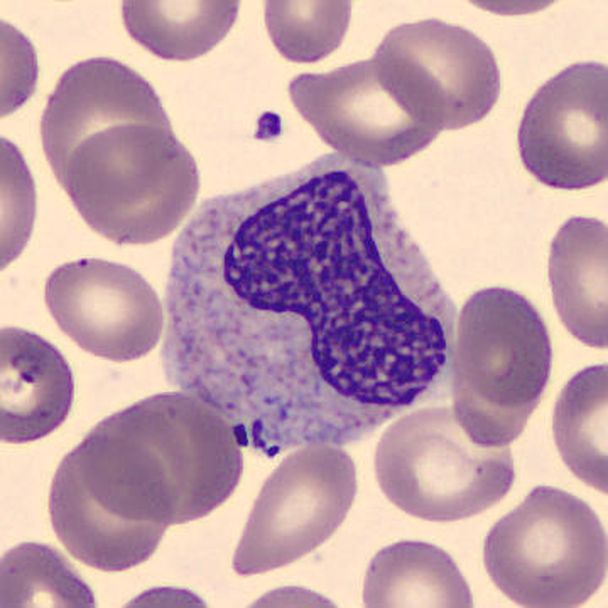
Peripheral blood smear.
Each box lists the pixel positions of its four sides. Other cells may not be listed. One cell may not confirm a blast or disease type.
left=161, top=144, right=459, bottom=456: metamyelocyte